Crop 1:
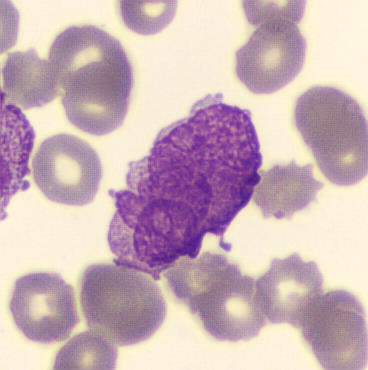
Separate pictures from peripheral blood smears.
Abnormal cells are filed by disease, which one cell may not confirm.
Acute promyelocytic leukemia (AML-M3) cell.
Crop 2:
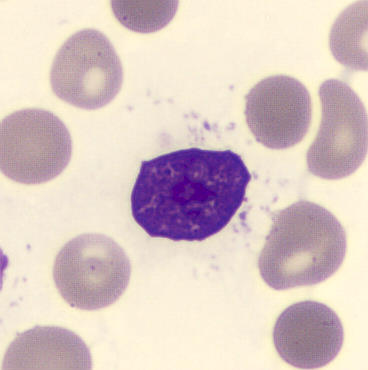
Lysed cell.
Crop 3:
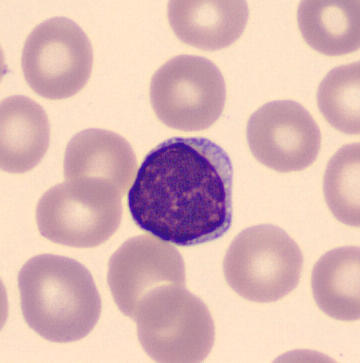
Chronic lymphocytic leukemia cell.
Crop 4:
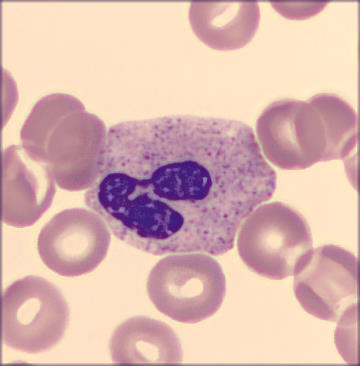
Neutrophil.
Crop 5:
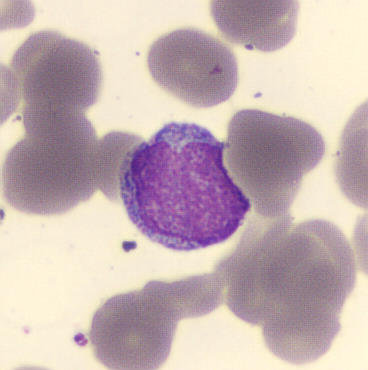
Monoblast.
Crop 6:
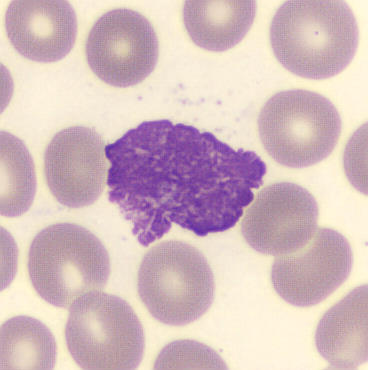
Lysed cell.